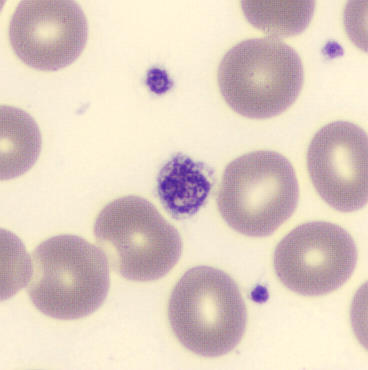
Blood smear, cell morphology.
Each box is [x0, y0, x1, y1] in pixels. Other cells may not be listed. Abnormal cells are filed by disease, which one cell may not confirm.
[149, 145, 222, 212]: giant platelet